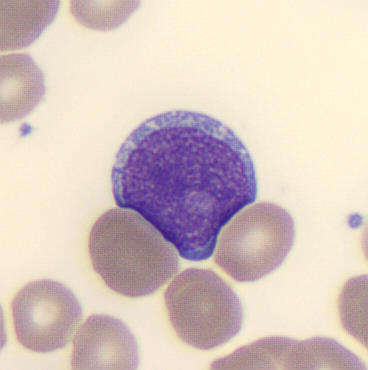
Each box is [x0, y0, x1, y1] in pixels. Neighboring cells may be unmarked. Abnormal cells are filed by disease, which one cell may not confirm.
Microscope photo of a blood film.
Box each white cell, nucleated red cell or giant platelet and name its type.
Undifferentiated blast: [108, 105, 260, 259]